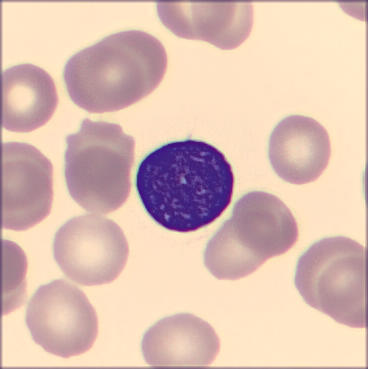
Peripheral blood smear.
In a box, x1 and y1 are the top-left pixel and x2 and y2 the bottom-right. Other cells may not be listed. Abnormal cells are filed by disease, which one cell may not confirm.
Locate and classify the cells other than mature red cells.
Lymphoblast: x1=134 y1=136 x2=234 y2=233